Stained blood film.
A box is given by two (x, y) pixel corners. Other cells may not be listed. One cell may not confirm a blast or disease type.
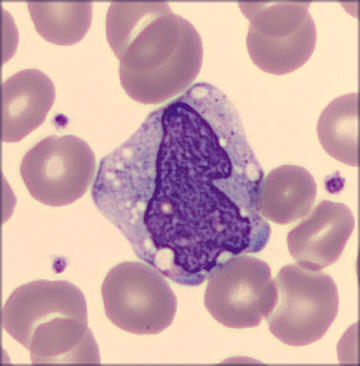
(91, 82)-(263, 289): monocyte